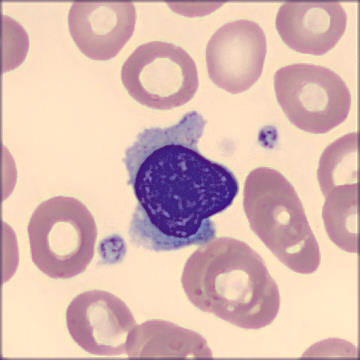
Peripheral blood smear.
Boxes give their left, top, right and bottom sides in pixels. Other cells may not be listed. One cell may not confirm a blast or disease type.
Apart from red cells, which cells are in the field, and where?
Large granular lymphocyte: left=124, top=113, right=238, bottom=254